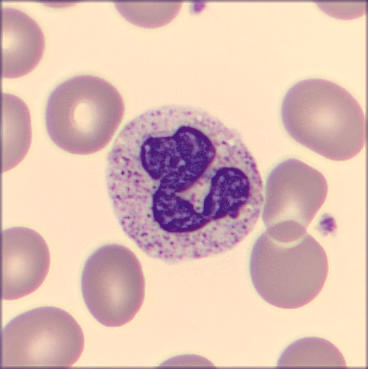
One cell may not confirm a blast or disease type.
Microscope photo of a blood film.
Cell type: neutrophil.